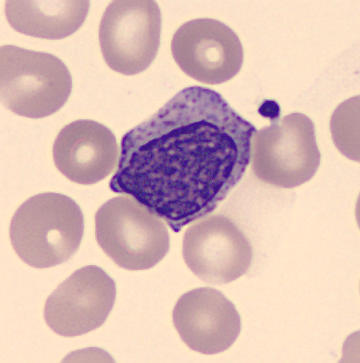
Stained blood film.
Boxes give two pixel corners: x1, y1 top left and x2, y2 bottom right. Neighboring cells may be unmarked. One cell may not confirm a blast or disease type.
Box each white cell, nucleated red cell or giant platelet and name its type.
Myelocyte: x1=111 y1=84 x2=253 y2=232